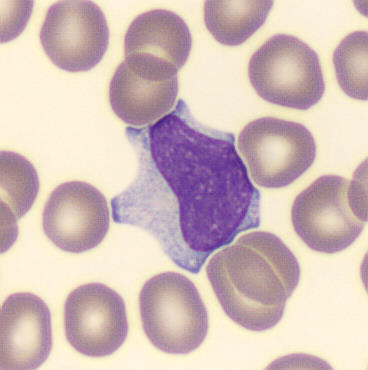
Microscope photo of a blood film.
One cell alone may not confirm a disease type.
Classified as a hyperbasophilic/activated lymphocyte.